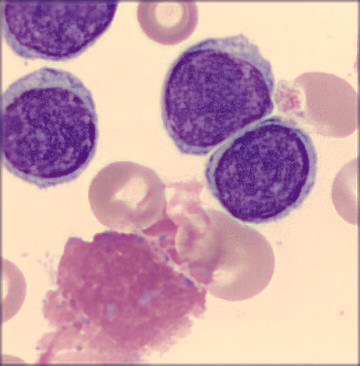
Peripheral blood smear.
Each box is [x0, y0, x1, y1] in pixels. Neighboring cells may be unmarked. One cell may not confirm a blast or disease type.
3 cells are marked: chronic lymphocytic leukemia cell (3).
Chronic lymphocytic leukemia cell: [0, 67, 100, 190]
Chronic lymphocytic leukemia cell: [159, 34, 275, 155]
Chronic lymphocytic leukemia cell: [205, 117, 319, 224]